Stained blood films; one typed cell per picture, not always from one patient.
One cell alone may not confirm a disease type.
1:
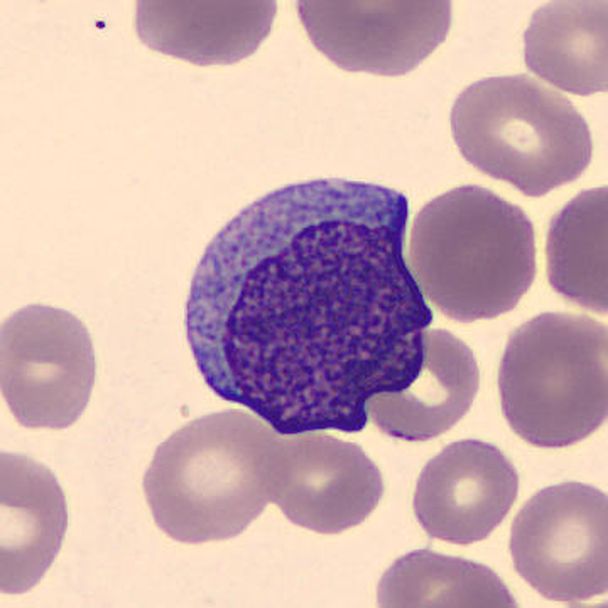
Myeloblast.
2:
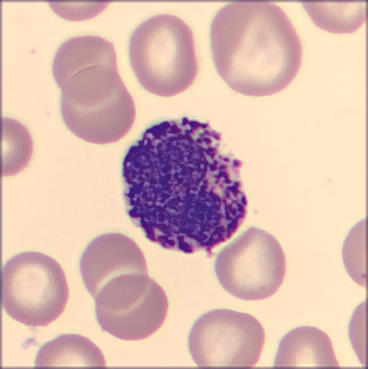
Basophil.
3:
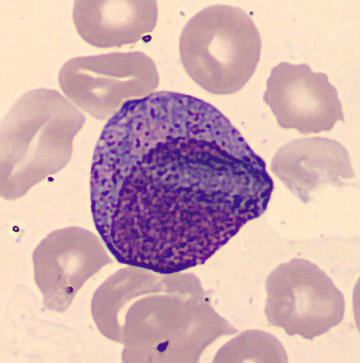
Promyelocyte.